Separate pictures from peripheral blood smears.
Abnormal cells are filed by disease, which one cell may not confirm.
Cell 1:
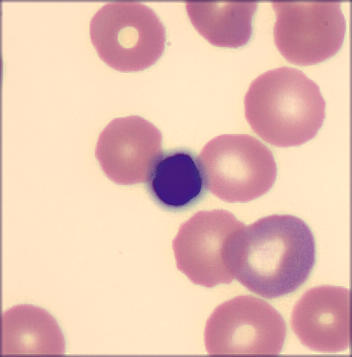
Erythroblast.
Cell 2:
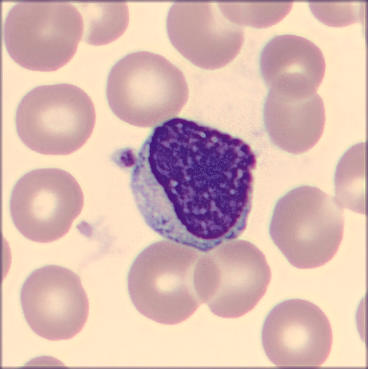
Chronic lymphocytic leukemia cell.
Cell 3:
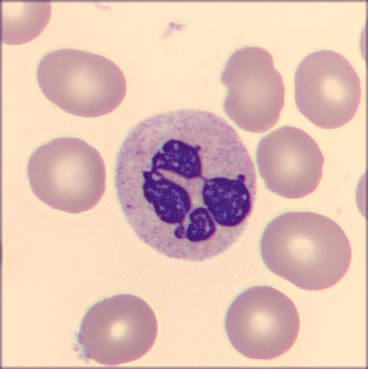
Neutrophil.
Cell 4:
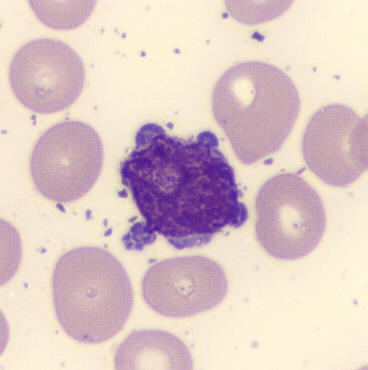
Lymphoblast.